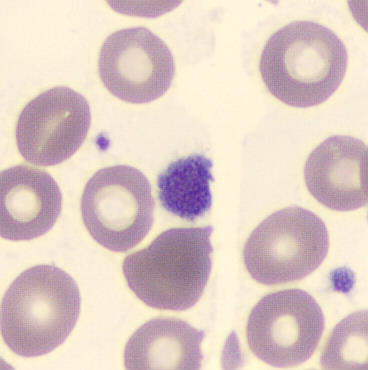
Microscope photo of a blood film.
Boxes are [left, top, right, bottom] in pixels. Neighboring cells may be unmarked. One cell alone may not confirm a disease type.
Giant platelet: [149, 147, 219, 226]